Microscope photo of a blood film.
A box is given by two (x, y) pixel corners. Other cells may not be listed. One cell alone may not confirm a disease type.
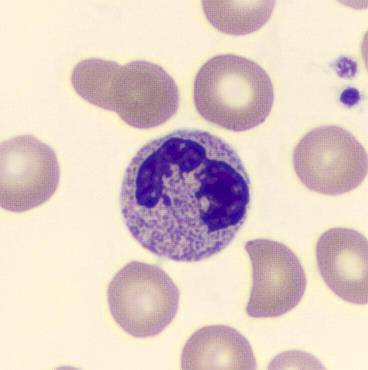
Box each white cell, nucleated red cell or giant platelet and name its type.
Neutrophil: (116, 125)-(255, 265)